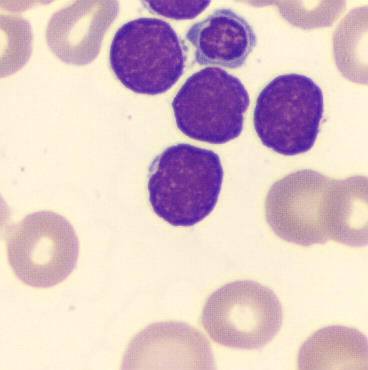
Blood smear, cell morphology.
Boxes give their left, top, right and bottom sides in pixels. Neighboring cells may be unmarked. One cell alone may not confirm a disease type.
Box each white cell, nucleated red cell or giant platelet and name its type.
Follicular lymphoma cell: left=108, top=15, right=186, bottom=94
Follicular lymphoma cell: left=144, top=141, right=226, bottom=227
Follicular lymphoma cell: left=170, top=66, right=250, bottom=144
Erythroblast: left=182, top=10, right=267, bottom=63
Follicular lymphoma cell: left=258, top=60, right=338, bottom=144
5 cells are marked: follicular lymphoma cell (4) and erythroblast (1).